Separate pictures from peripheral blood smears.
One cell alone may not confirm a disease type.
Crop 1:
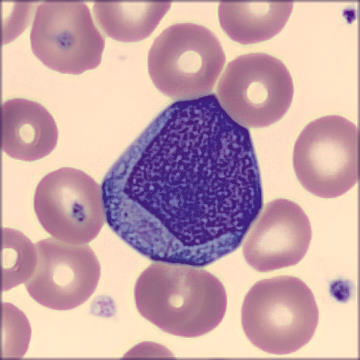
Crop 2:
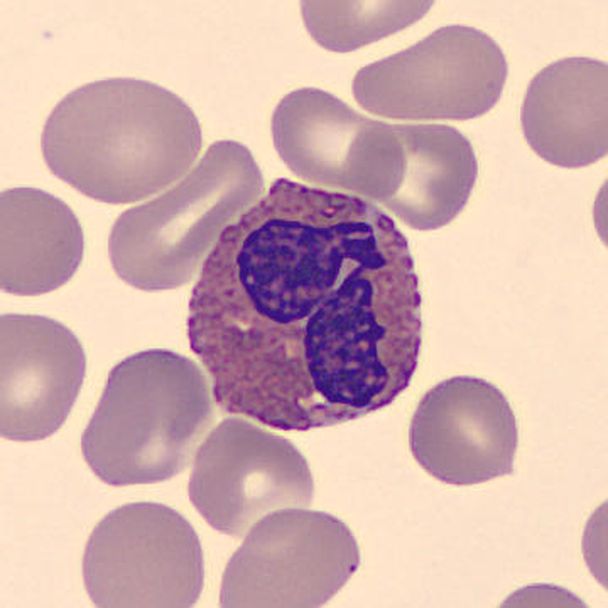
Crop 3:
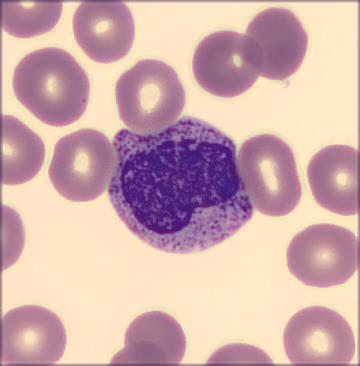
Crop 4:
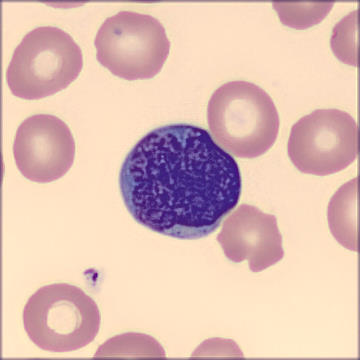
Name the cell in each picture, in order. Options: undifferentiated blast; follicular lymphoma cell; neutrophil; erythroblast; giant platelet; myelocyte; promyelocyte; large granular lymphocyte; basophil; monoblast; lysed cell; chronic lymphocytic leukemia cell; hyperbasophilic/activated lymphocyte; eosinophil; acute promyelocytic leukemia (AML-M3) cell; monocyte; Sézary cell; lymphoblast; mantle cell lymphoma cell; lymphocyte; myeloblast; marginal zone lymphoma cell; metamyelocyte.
Crop 1: myeloblast
Crop 2: eosinophil
Crop 3: metamyelocyte
Crop 4: undifferentiated blast